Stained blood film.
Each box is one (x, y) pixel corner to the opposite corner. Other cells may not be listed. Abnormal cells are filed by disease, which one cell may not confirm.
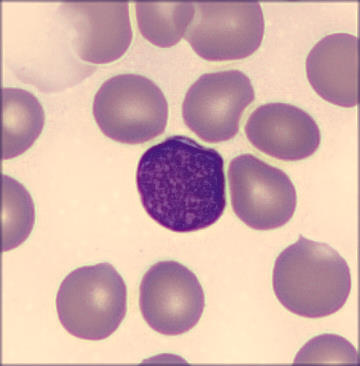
Follicular lymphoma cell: (135, 134) to (226, 233)